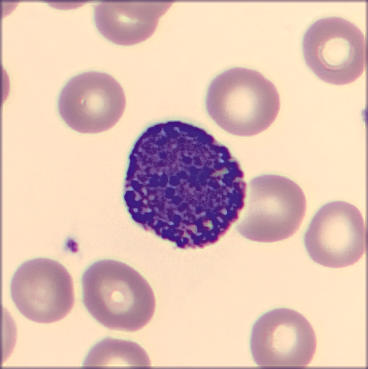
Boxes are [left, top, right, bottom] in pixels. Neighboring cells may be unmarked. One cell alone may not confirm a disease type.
Microscope photo of a blood film.
Basophil: [123, 115, 246, 251]